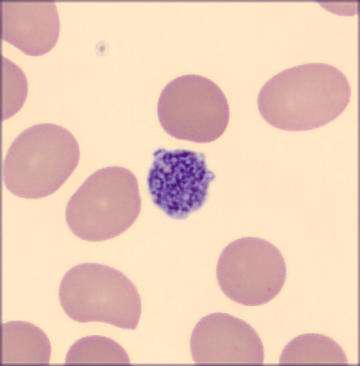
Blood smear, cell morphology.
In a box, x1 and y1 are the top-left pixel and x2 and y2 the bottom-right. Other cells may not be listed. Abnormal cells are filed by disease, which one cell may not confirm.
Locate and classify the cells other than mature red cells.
Giant platelet: x1=143 y1=148 x2=216 y2=219